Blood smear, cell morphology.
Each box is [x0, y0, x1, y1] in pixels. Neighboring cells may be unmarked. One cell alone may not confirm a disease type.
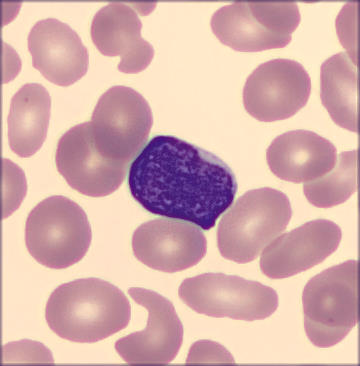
Lymphoblast: [126, 132, 238, 229]